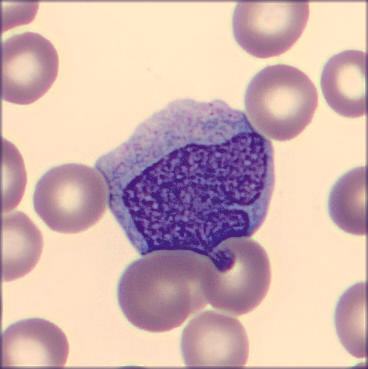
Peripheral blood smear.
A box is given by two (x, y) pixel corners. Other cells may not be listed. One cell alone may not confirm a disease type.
(94, 97)-(277, 265): monocyte